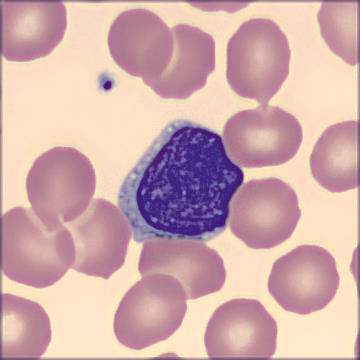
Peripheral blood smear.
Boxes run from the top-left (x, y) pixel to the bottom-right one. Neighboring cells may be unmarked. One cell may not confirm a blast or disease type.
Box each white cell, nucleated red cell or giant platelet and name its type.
Chronic lymphocytic leukemia cell: (118, 118) to (245, 244)